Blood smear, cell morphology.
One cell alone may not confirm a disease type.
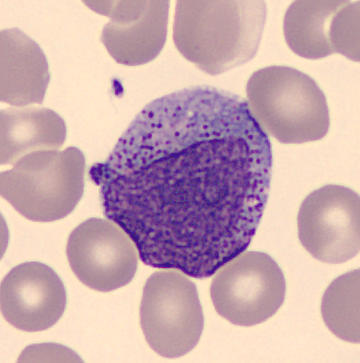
Promyelocyte.